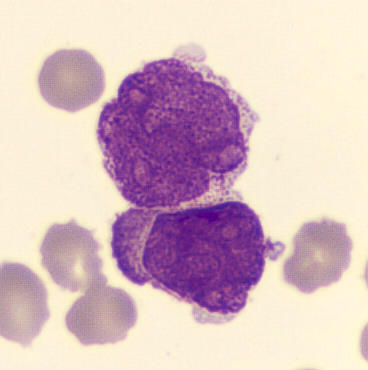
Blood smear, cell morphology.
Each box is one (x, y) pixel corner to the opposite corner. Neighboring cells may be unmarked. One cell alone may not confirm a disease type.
(96, 45) to (259, 209): acute promyelocytic leukemia (AML-M3) cell
(110, 183) to (268, 326): acute promyelocytic leukemia (AML-M3) cell